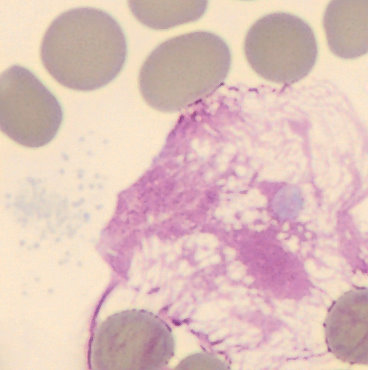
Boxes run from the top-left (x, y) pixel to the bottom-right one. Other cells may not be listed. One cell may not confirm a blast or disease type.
Blood smear, cell morphology.
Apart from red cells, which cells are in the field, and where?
Lysed cell: (102, 76) to (366, 358)